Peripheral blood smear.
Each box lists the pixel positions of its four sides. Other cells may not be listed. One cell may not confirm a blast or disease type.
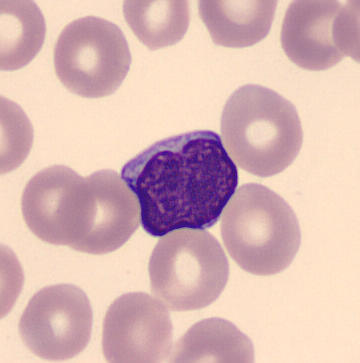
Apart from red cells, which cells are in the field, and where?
Chronic lymphocytic leukemia cell: left=121, top=128, right=238, bottom=237